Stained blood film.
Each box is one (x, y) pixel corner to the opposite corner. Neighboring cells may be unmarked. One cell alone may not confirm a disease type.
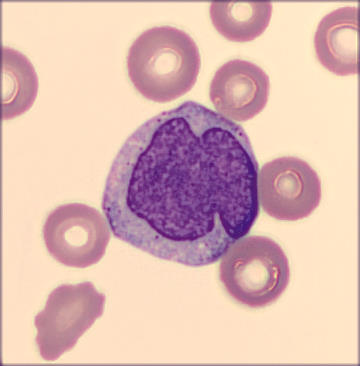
Monocyte: (100, 100) to (260, 268)